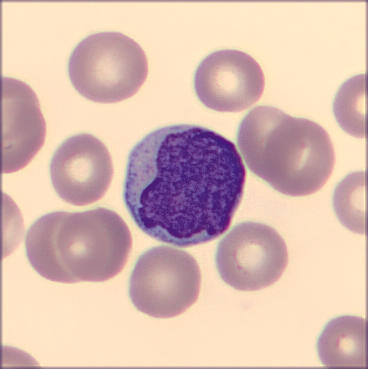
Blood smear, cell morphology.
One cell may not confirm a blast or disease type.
Undifferentiated blast.